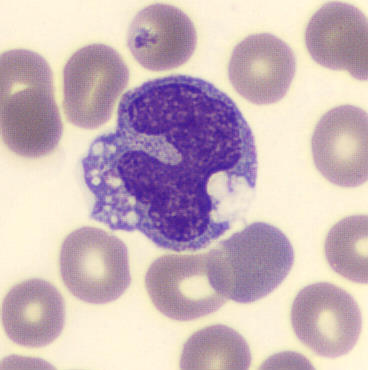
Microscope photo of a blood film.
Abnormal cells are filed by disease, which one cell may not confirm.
Monocyte.